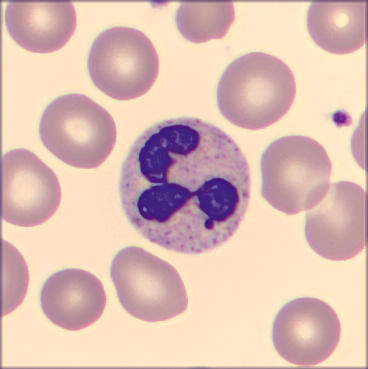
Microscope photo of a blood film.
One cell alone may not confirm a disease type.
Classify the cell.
This is a neutrophil.